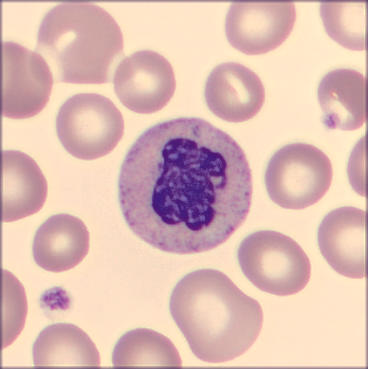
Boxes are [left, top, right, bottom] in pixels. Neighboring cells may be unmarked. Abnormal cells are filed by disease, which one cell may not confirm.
Blood smear, cell morphology.
Neutrophil: [115, 116, 254, 256]